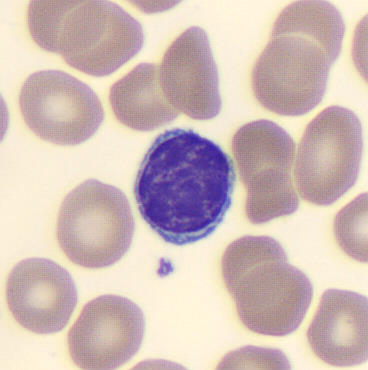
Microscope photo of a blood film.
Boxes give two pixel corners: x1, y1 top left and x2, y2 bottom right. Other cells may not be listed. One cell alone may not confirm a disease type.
Chronic lymphocytic leukemia cell: x1=132 y1=125 x2=237 y2=247